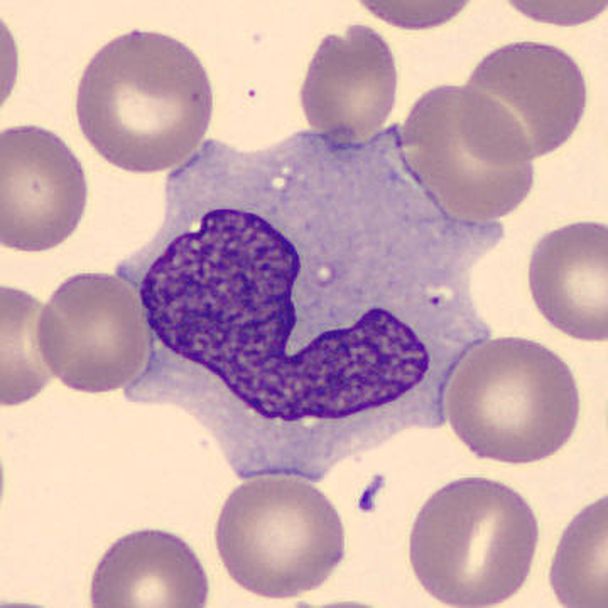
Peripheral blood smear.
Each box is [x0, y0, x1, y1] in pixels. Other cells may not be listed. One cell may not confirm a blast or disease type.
Monocyte: [126, 121, 495, 484]